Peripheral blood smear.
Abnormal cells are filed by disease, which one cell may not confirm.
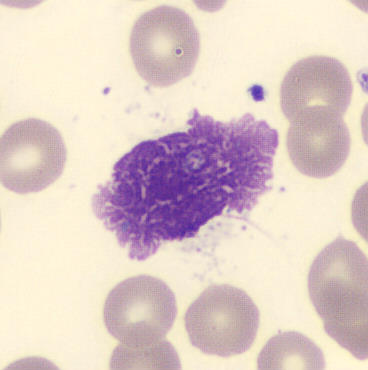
Cell type: lysed cell.